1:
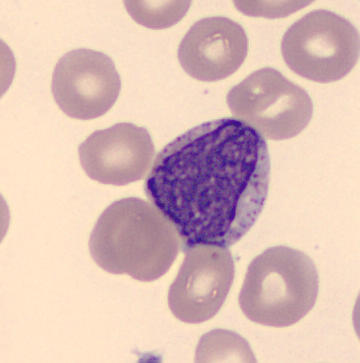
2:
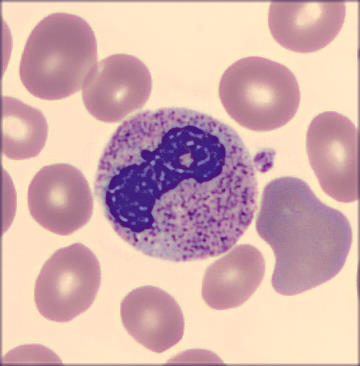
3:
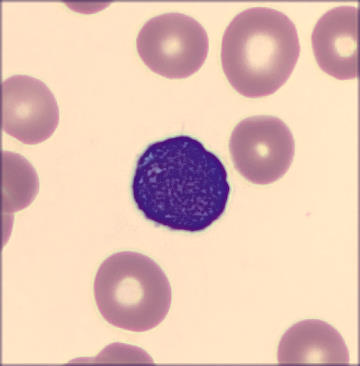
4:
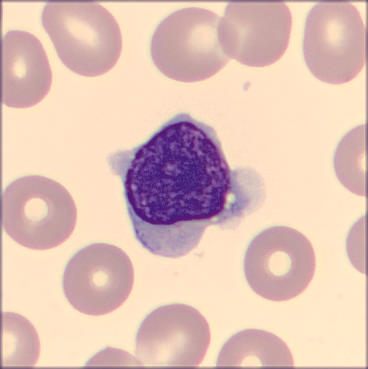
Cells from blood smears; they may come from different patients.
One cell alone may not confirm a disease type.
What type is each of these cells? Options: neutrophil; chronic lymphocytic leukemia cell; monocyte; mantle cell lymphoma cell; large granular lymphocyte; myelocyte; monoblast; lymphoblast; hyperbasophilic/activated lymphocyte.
1: myelocyte
2: neutrophil
3: lymphoblast
4: chronic lymphocytic leukemia cell